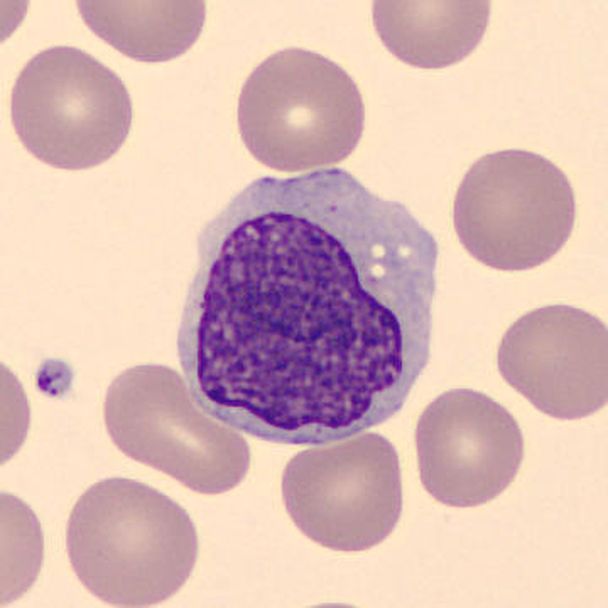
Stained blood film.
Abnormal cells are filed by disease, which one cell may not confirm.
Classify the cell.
Hyperbasophilic/activated lymphocyte.